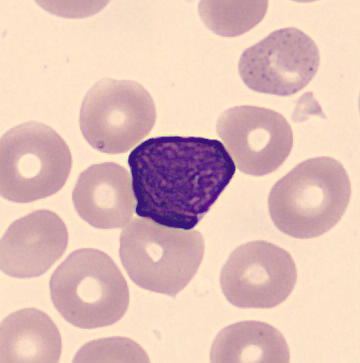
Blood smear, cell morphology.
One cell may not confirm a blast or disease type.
The cell is a follicular lymphoma cell.